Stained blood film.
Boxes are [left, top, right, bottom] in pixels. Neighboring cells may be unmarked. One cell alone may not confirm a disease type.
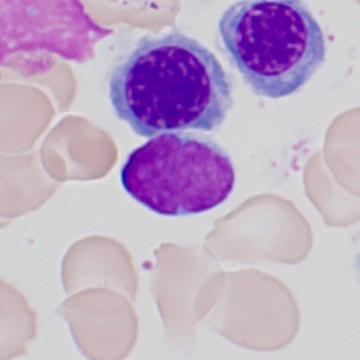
3 cells are marked: erythroblast (2) and follicular lymphoma cell (1).
[86, 27, 238, 117]: erythroblast
[118, 130, 238, 219]: follicular lymphoma cell
[211, 1, 334, 89]: erythroblast